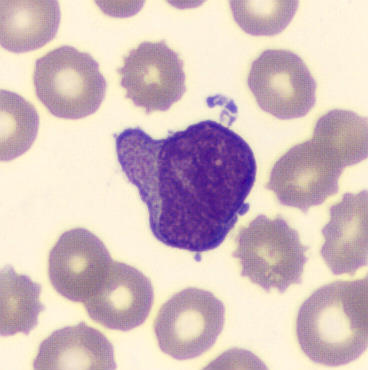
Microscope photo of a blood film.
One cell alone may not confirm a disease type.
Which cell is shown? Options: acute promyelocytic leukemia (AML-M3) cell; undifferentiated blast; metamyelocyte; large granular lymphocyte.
The cell is an acute promyelocytic leukemia (AML-M3) cell.